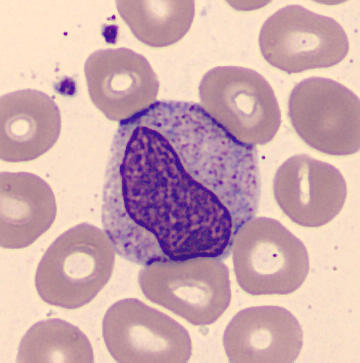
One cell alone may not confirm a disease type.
Peripheral blood smear.
Myelocyte or metamyelocyte (labeled differently on repeated readings).